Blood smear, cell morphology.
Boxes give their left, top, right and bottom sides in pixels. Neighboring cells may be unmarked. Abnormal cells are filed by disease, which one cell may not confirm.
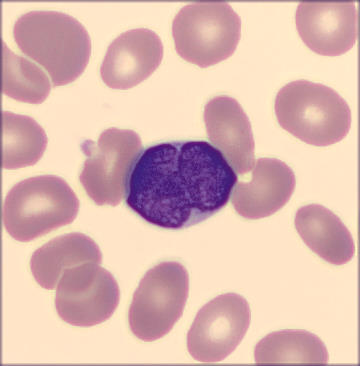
Lymphoblast: left=121, top=136, right=236, bottom=230